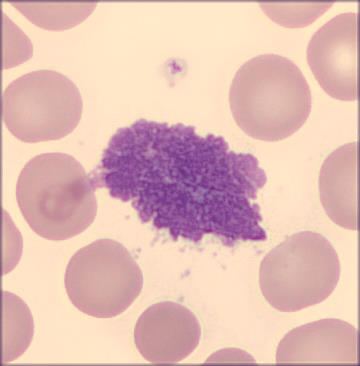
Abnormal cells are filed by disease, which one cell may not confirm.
Peripheral blood smear.
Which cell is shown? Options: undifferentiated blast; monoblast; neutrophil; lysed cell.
Lysed cell.